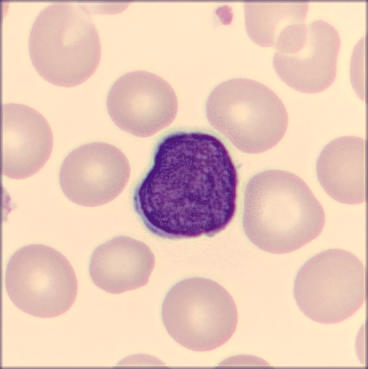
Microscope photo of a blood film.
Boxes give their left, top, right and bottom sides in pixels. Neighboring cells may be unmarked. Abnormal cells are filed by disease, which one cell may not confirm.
left=133, top=127, right=238, bottom=240: Sézary cell